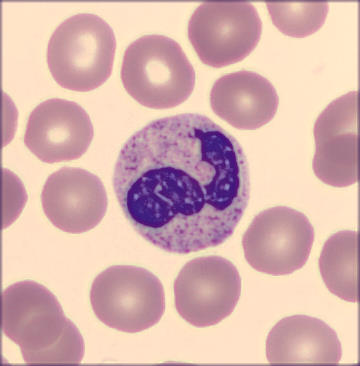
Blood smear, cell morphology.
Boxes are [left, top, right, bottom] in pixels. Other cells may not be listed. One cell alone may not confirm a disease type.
[111, 111, 252, 257]: neutrophil